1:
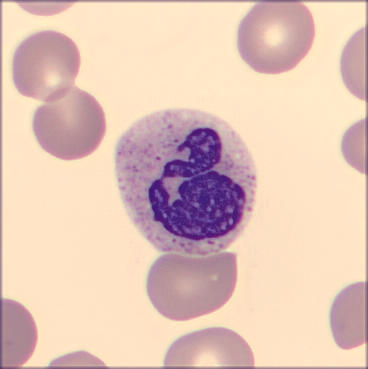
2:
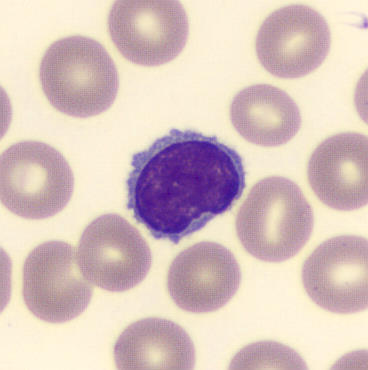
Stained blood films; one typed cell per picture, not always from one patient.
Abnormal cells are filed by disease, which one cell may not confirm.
1: neutrophil
2: lymphocyte